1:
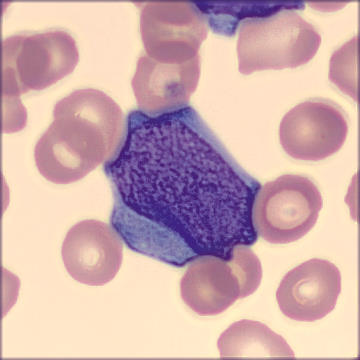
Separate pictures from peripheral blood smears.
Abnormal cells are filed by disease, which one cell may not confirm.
Lymphoblast.
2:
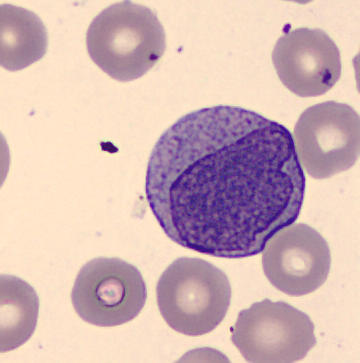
Acute promyelocytic leukemia (AML-M3) cell.
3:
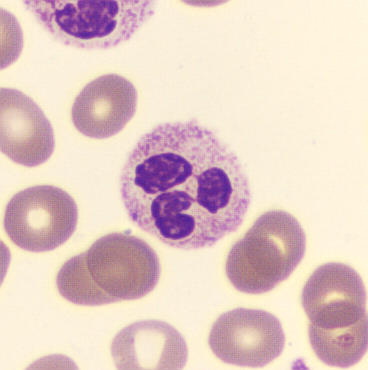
Neutrophil.
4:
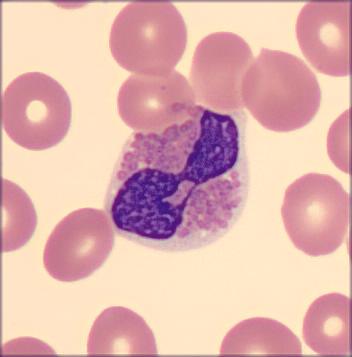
Eosinophil.